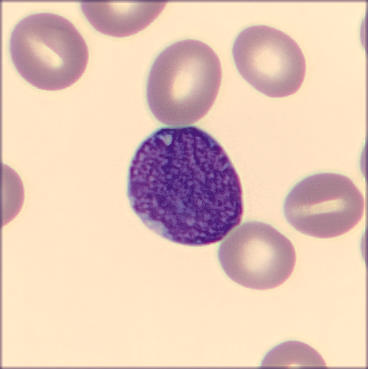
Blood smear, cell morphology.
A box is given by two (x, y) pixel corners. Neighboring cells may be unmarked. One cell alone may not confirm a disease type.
(125, 124)-(244, 247): lymphoblast